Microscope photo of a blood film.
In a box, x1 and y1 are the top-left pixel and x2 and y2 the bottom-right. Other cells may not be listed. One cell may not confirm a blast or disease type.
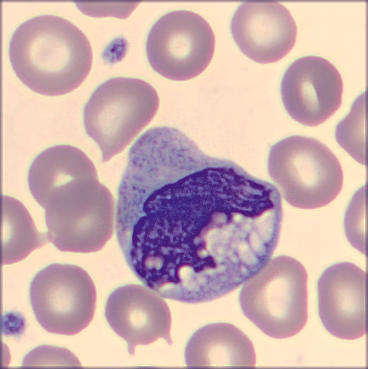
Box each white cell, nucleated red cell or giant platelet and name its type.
Monocyte: x1=112 y1=126 x2=283 y2=304